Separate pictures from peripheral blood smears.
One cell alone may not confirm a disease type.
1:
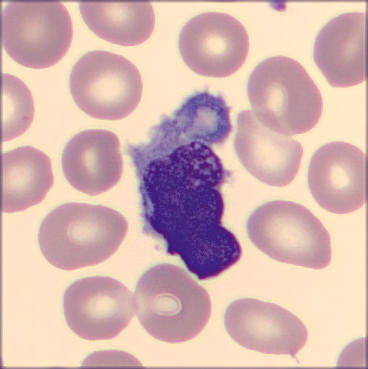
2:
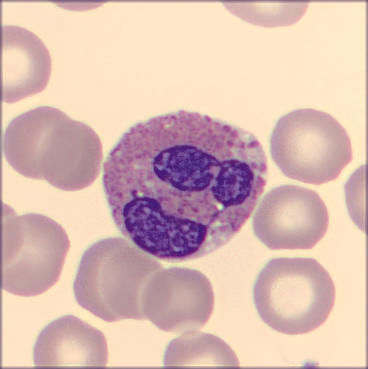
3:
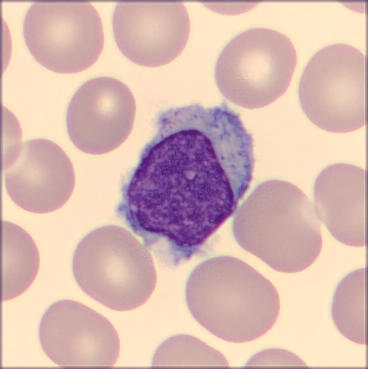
1: Sézary cell
2: eosinophil
3: marginal zone lymphoma cell